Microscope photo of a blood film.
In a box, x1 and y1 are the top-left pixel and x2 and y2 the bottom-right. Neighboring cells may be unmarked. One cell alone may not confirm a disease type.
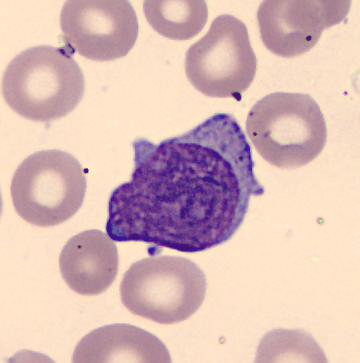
Lymphoblast: x1=103 y1=114 x2=260 y2=257